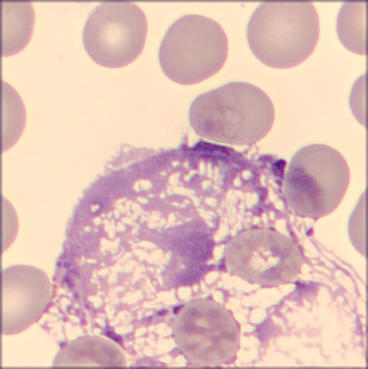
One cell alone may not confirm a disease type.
Microscope photo of a blood film.
Cell type: lysed cell.